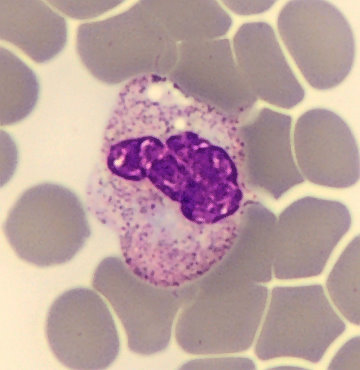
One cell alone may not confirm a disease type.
Stained blood film.
Classified as a neutrophil.